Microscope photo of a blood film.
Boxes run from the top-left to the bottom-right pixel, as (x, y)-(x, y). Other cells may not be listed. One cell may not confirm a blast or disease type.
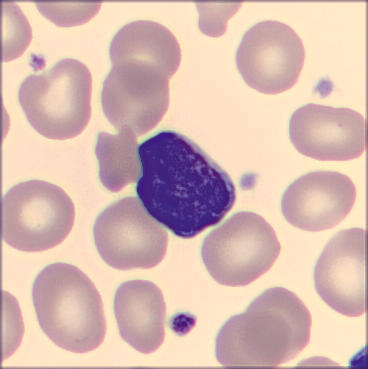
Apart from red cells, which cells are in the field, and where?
Chronic lymphocytic leukemia cell: (134, 127)-(235, 238)
Chronic lymphocytic leukemia cell: (343, 338)-(367, 368)